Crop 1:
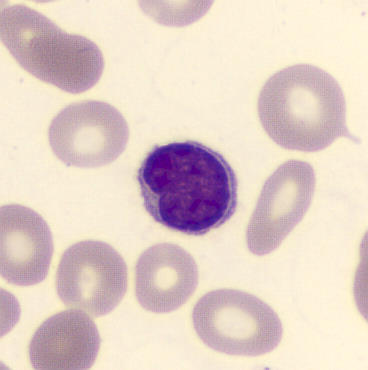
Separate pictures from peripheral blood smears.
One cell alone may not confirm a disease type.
Lymphocyte.
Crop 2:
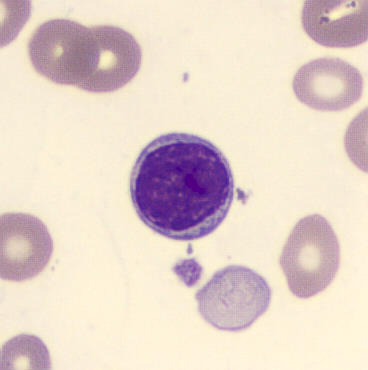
Lymphocyte.
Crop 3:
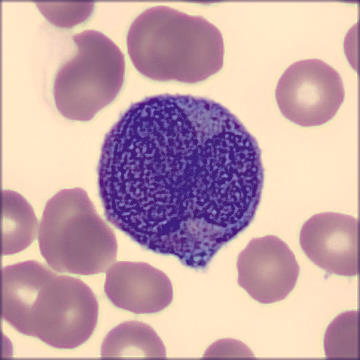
Acute promyelocytic leukemia (AML-M3) cell.
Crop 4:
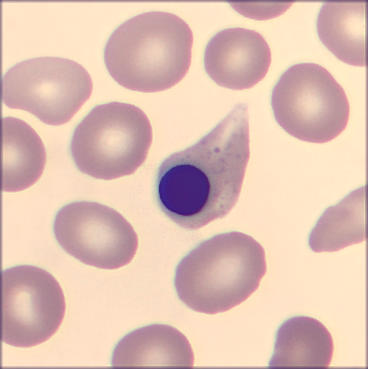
Erythroblast.
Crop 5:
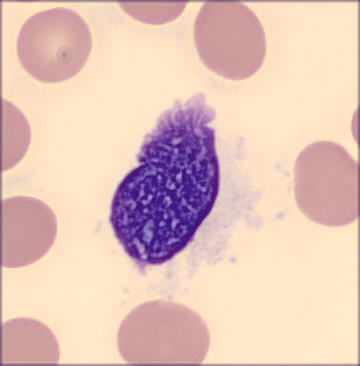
Lysed cell.
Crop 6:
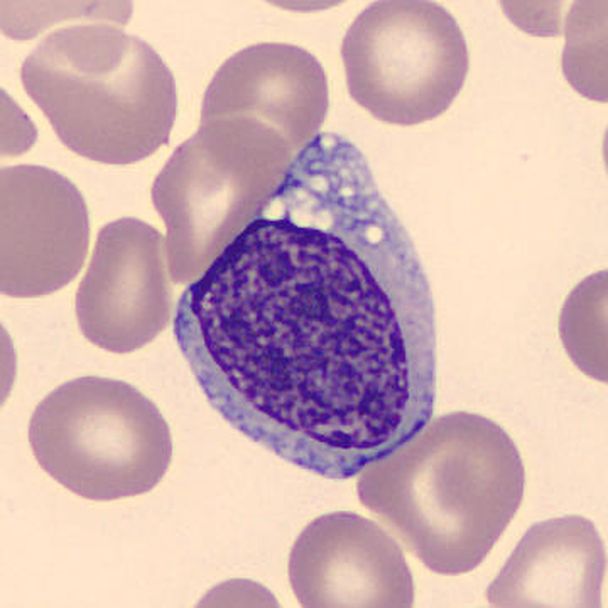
Monoblast.